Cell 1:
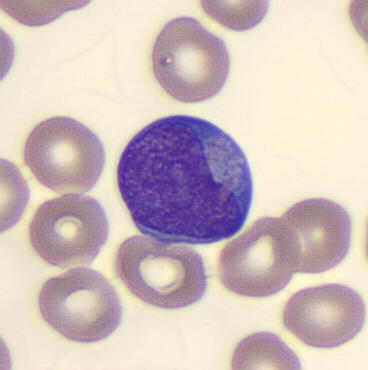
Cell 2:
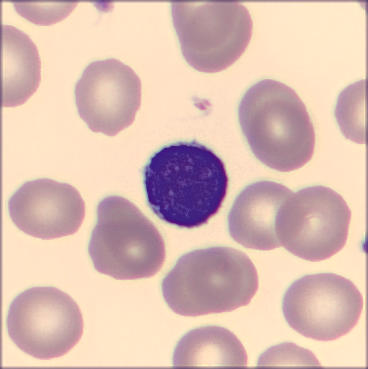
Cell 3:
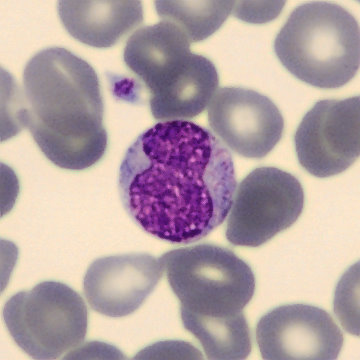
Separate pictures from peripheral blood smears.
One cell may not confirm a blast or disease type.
Cell 1: myeloblast
Cell 2: lymphoblast
Cell 3: metamyelocyte